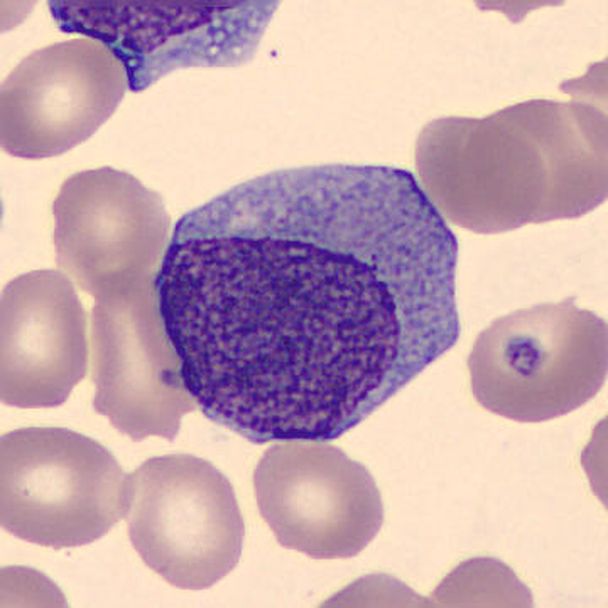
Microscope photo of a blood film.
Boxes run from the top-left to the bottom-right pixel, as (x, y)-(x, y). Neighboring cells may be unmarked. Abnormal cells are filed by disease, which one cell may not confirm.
(159, 149)-(487, 441): monocyte